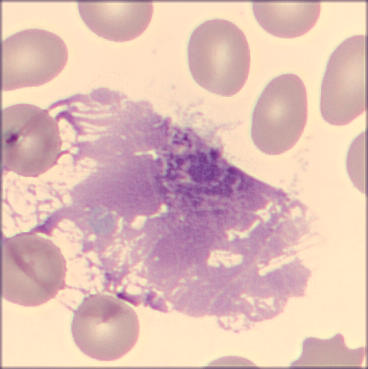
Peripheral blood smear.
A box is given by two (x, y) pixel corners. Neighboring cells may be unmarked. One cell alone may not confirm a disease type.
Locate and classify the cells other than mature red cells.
Lysed cell: (14, 96)-(314, 325)